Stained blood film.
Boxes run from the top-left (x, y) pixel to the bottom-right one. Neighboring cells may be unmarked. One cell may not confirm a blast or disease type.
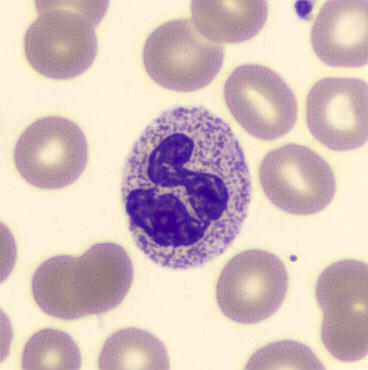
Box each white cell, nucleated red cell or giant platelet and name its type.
Neutrophil: (118, 104) to (256, 270)